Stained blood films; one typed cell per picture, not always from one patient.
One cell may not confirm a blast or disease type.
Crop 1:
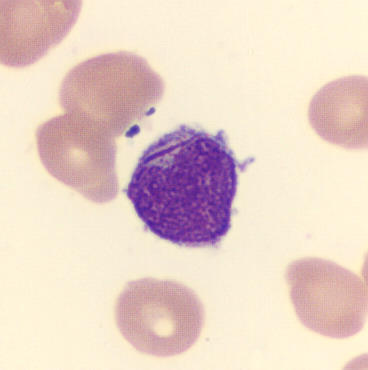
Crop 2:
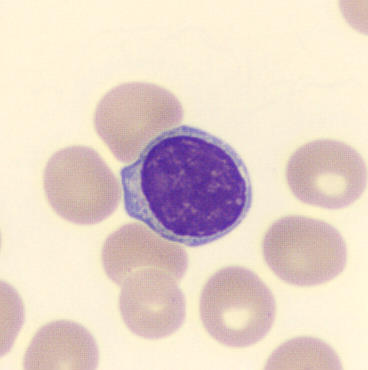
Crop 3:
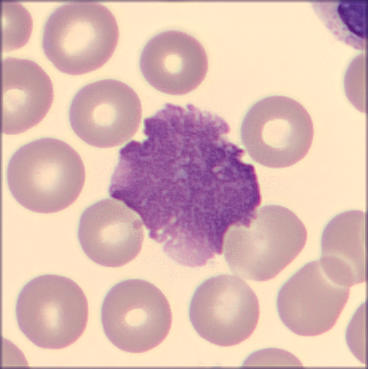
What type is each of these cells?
Crop 1: acute promyelocytic leukemia (AML-M3) cell
Crop 2: marginal zone lymphoma cell
Crop 3: lysed cell